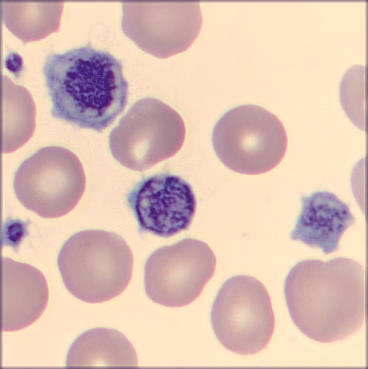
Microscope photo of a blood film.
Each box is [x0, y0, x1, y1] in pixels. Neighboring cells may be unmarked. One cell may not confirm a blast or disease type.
[42, 45, 129, 130]: giant platelet